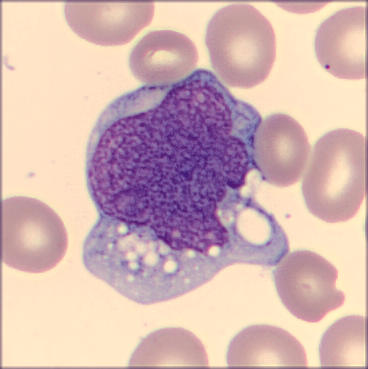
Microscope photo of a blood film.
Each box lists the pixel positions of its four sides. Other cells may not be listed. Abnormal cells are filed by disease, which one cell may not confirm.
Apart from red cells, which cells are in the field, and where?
Monoblast: left=82, top=65, right=278, bottom=307